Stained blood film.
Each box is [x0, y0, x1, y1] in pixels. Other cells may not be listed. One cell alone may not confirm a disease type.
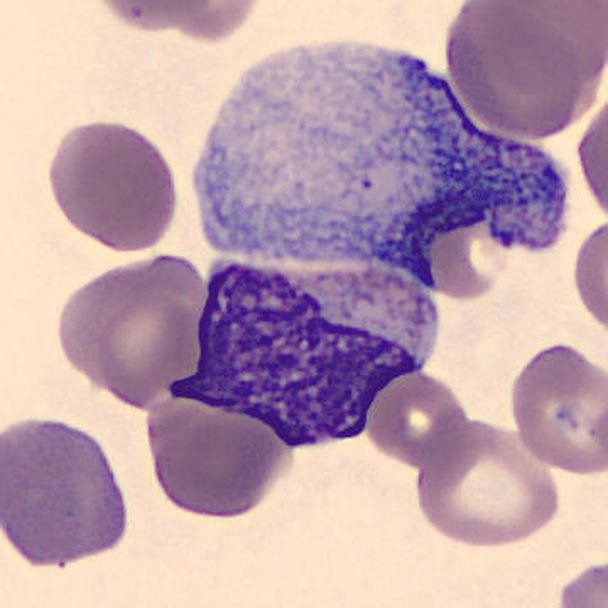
[130, 273, 466, 457]: metamyelocyte